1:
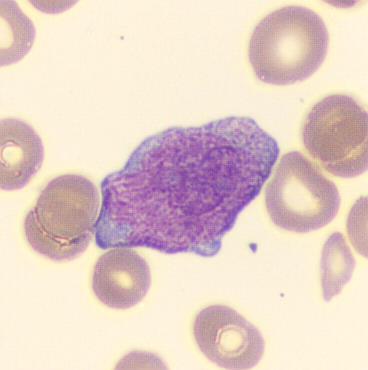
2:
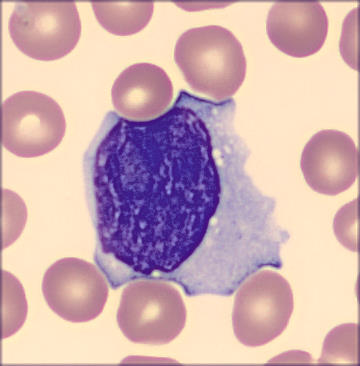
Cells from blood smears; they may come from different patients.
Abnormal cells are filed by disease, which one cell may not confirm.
1: acute promyelocytic leukemia (AML-M3) cell
2: marginal zone lymphoma cell